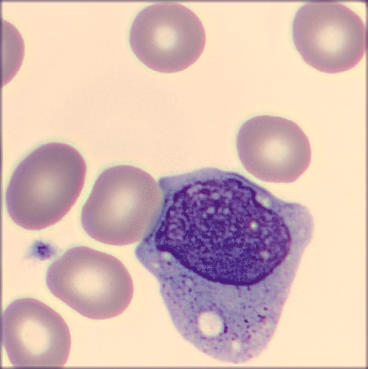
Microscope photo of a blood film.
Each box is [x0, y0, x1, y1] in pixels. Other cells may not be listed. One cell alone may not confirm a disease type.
[136, 163, 310, 365]: monocyte